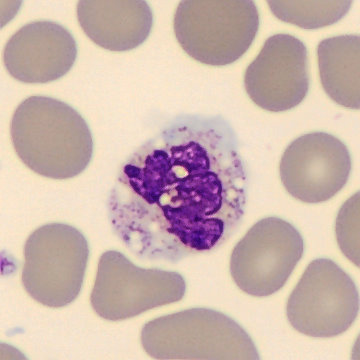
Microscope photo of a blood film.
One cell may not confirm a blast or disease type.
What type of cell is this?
Neutrophil.